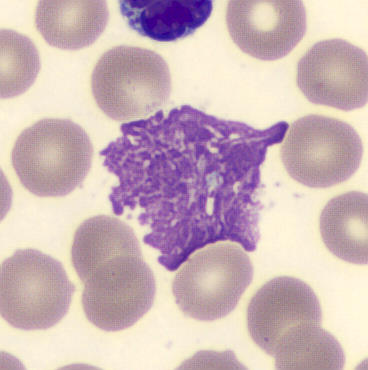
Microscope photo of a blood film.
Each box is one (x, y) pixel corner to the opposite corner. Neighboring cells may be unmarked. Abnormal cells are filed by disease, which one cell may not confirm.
Lysed cell: (99, 101) to (276, 270)